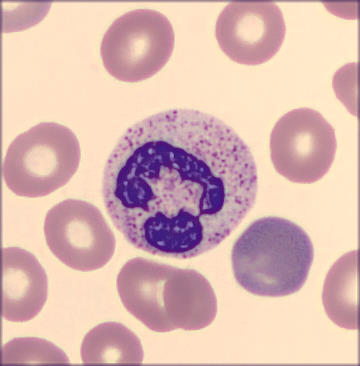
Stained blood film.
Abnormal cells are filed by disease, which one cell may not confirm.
The cell is a neutrophil.